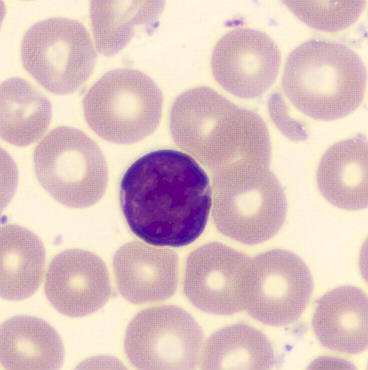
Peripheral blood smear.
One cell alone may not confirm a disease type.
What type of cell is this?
This is a follicular lymphoma cell.